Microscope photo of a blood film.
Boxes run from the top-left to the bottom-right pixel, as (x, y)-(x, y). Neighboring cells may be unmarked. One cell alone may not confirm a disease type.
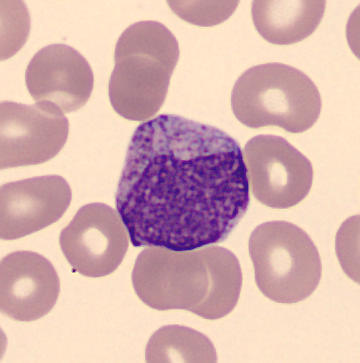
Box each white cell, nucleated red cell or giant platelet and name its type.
Myelocyte: (112, 112)-(251, 253)